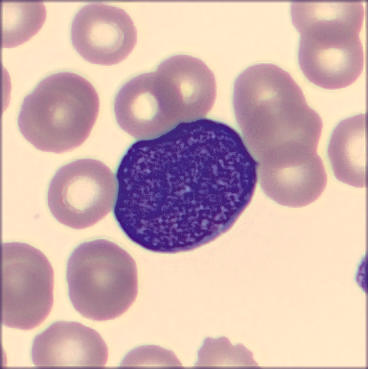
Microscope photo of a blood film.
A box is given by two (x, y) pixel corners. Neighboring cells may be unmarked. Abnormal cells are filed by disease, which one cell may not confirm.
Lymphoblast: (111, 117)-(259, 256)